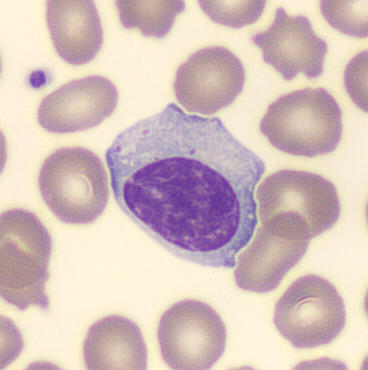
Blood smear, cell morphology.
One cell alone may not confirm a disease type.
The cell is a large granular lymphocyte.